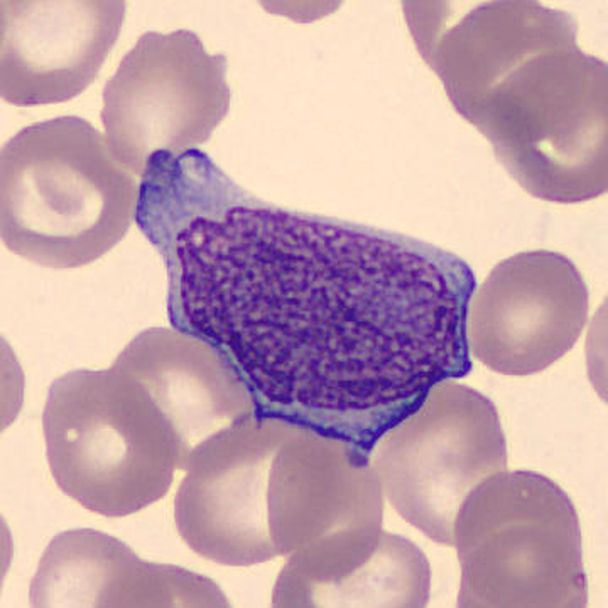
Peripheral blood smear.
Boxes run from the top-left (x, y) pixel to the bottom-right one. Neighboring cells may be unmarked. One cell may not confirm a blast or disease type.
Myeloblast: (138, 156) to (475, 452)